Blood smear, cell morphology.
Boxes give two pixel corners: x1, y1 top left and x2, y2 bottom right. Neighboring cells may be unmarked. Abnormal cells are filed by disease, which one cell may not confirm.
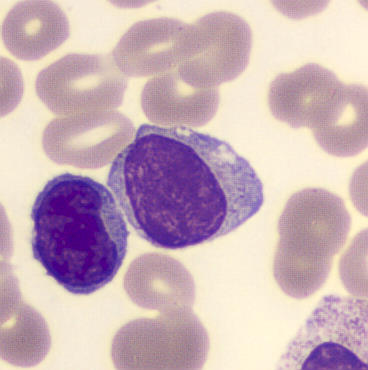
Lymphocyte: x1=29 y1=171 x2=128 y2=294
Large granular lymphocyte: x1=105 y1=122 x2=264 y2=251